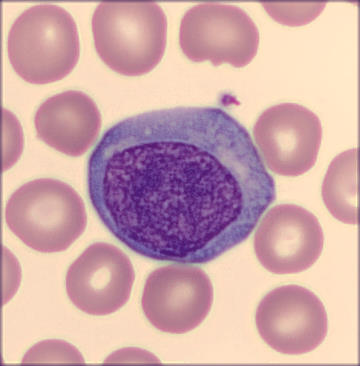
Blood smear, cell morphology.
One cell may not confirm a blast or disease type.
Classified as a hyperbasophilic/activated lymphocyte.